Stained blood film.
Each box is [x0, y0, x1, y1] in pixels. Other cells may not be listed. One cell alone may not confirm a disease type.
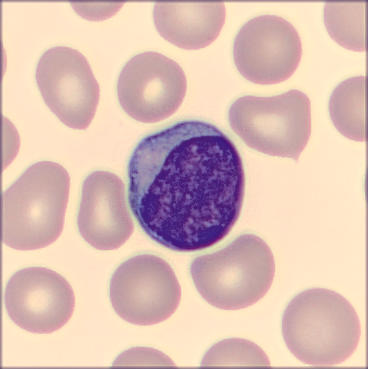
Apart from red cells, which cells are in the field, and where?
Chronic lymphocytic leukemia cell: [124, 117, 246, 253]